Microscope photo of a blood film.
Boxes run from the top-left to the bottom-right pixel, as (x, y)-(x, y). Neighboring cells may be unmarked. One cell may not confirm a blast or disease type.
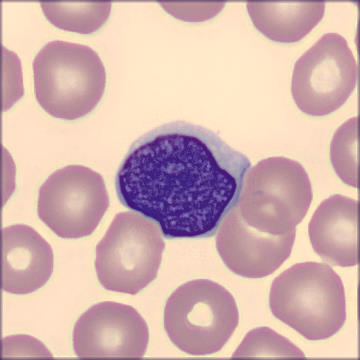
(114, 118)-(249, 240): Sézary cell